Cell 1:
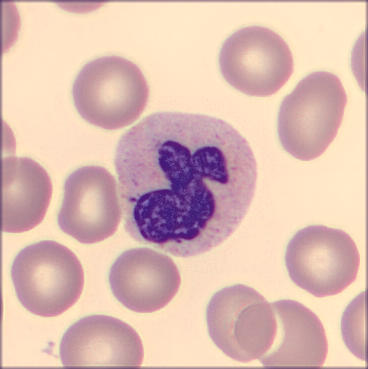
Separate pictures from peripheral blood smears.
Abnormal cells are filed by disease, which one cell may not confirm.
Neutrophil.
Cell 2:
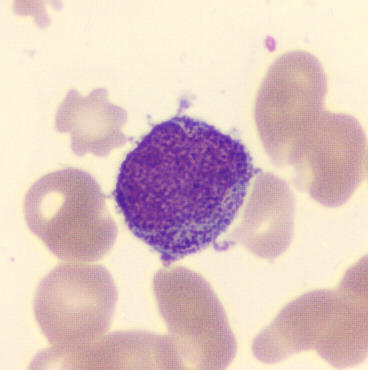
Acute promyelocytic leukemia (AML-M3) cell.
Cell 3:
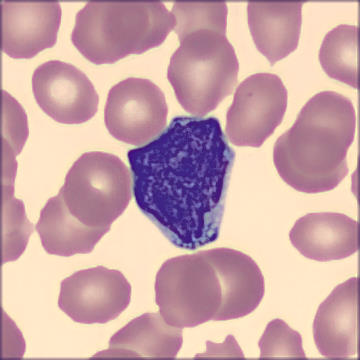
Chronic lymphocytic leukemia cell.
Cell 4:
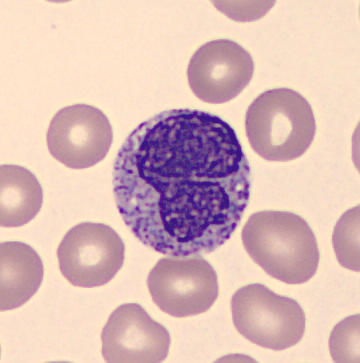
Metamyelocyte.
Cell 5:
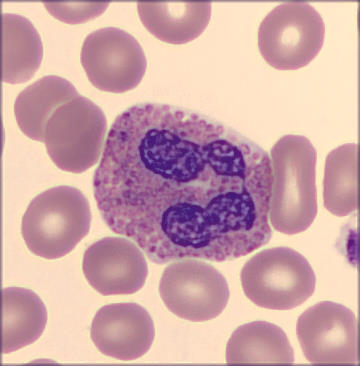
Eosinophil.
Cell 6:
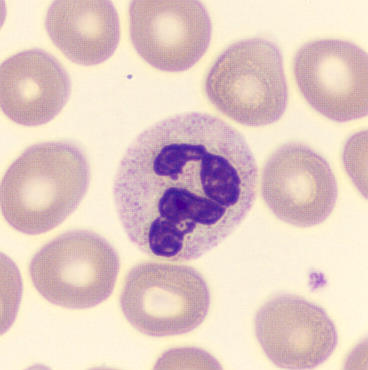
Neutrophil.
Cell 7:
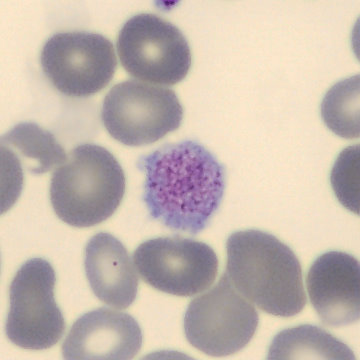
Giant platelet.
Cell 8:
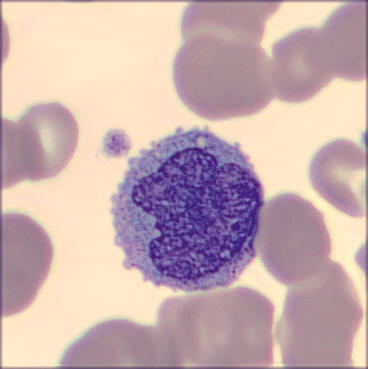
Monocyte.